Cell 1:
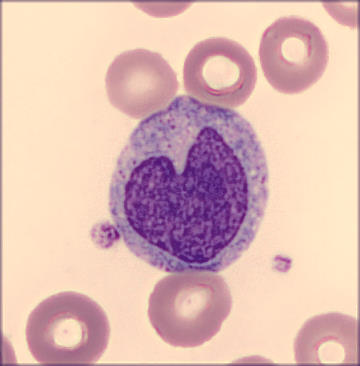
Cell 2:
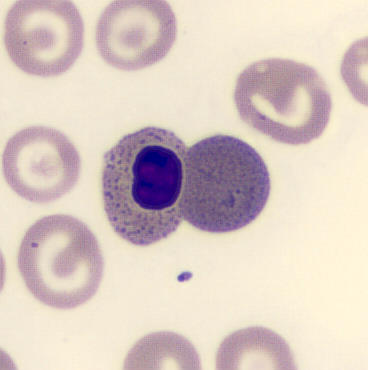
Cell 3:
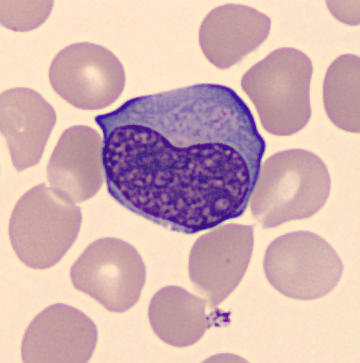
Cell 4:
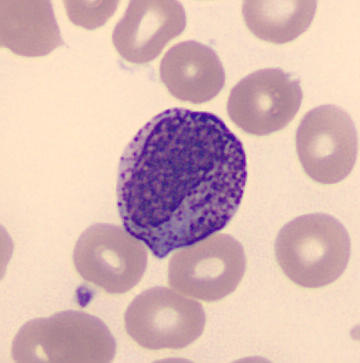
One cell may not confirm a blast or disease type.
Cells from blood smears; they may come from different patients.
Cell 1: monocyte
Cell 2: erythroblast
Cell 3: hyperbasophilic/activated lymphocyte
Cell 4: myelocyte